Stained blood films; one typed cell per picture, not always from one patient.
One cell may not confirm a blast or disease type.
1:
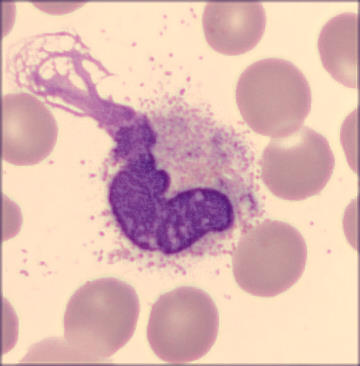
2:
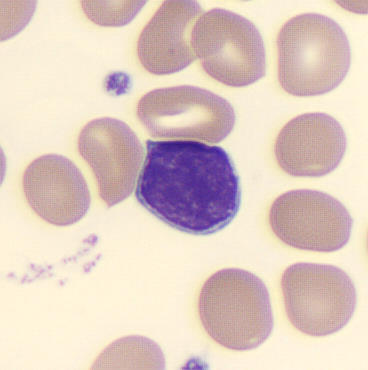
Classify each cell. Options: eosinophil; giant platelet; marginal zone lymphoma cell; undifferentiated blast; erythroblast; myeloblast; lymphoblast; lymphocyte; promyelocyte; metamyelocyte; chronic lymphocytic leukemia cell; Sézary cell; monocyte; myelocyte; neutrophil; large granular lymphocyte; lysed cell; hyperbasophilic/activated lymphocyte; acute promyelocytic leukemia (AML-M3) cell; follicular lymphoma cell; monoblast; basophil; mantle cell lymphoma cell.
1: lysed cell
2: chronic lymphocytic leukemia cell